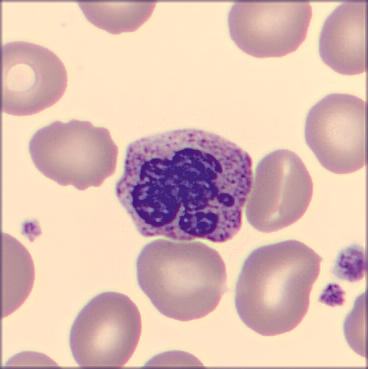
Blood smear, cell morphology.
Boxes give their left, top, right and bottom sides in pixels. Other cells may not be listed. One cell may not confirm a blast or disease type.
Neutrophil: left=115, top=125, right=253, bottom=245